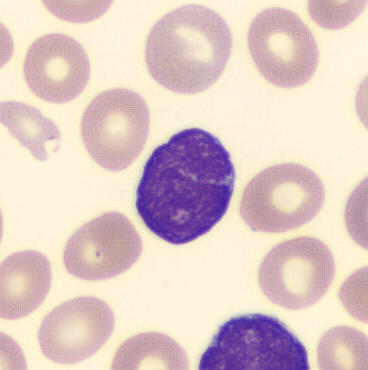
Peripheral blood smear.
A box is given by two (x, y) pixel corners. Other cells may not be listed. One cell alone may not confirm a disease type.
Mantle cell lymphoma cell: (134, 123)-(238, 246)
Mantle cell lymphoma cell: (190, 308)-(306, 370)